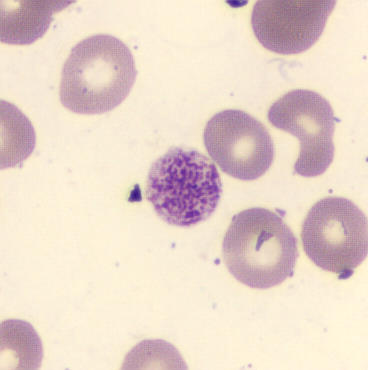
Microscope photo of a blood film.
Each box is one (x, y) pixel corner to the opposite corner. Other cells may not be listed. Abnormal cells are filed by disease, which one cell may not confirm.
Giant platelet: (142, 146) to (224, 227)